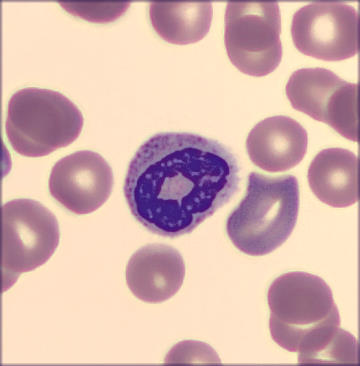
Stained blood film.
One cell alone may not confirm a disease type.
This is a neutrophil.